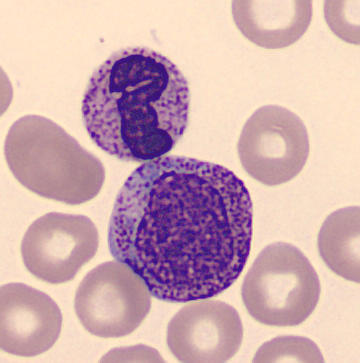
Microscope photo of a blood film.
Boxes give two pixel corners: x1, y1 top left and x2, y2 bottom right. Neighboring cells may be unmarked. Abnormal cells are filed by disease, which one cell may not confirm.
Promyelocyte: x1=105 y1=152 x2=254 y2=303